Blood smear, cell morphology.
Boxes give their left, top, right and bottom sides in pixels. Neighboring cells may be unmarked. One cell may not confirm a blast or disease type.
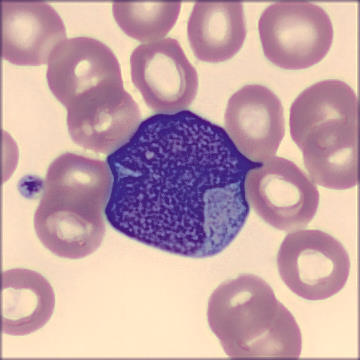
Myeloblast: left=99, top=108, right=253, bottom=260